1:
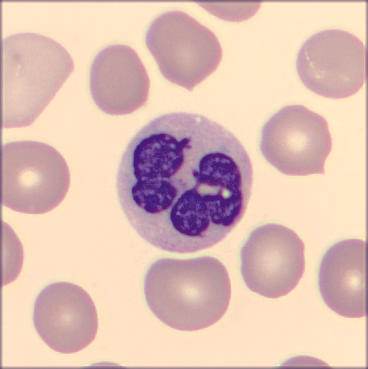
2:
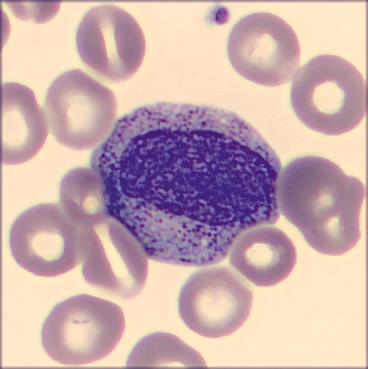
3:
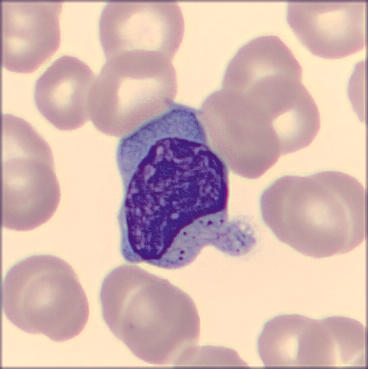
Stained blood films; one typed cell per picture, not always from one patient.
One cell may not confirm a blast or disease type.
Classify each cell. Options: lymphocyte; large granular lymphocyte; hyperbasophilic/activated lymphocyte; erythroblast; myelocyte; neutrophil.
1: neutrophil
2: myelocyte
3: large granular lymphocyte